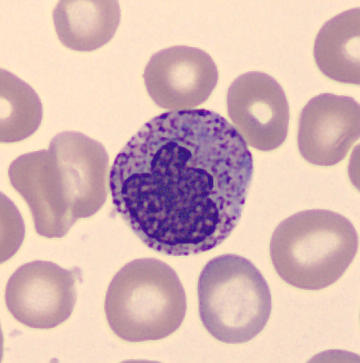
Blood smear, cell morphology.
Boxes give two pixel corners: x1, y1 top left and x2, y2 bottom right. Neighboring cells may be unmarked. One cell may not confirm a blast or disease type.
Metamyelocyte: x1=107 y1=105 x2=255 y2=256